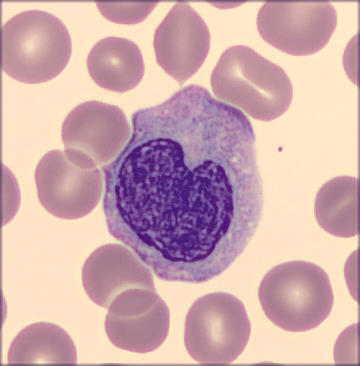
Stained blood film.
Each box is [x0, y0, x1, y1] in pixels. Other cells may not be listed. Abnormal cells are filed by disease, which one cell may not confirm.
Monocyte: [103, 84, 263, 286]